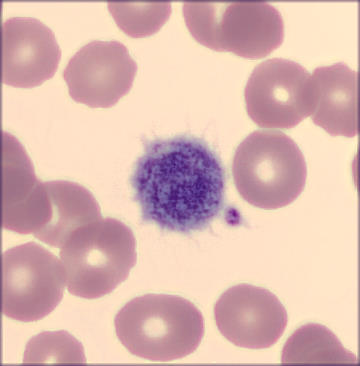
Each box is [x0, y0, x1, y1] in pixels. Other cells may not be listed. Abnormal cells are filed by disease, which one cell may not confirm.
Blood smear, cell morphology.
Giant platelet: [130, 134, 226, 234]